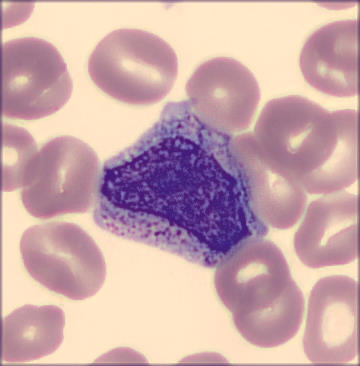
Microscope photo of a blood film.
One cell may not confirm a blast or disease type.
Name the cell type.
Myelocyte.